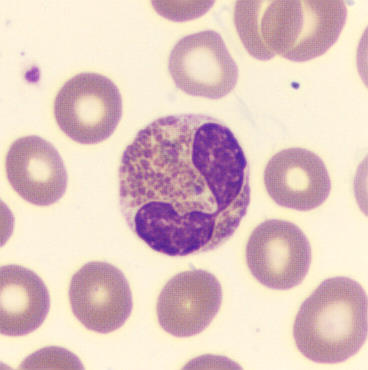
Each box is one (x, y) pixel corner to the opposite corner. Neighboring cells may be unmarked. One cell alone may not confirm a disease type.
Stained blood film.
Eosinophil: (114, 107) to (254, 259)